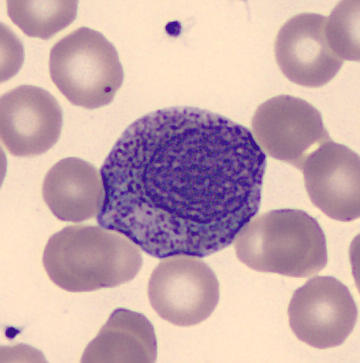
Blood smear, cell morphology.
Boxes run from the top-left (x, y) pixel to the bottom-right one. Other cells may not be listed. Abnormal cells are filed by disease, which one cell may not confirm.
(94, 102) to (268, 259): promyelocyte